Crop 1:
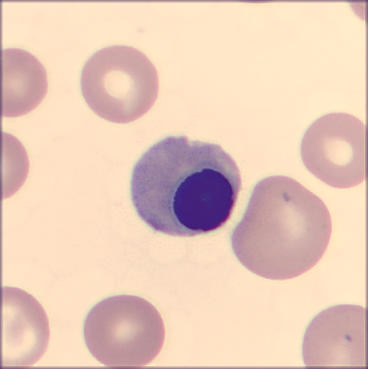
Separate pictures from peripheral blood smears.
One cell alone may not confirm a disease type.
Erythroblast.
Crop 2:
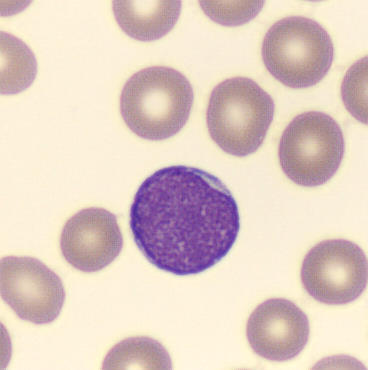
Undifferentiated blast.
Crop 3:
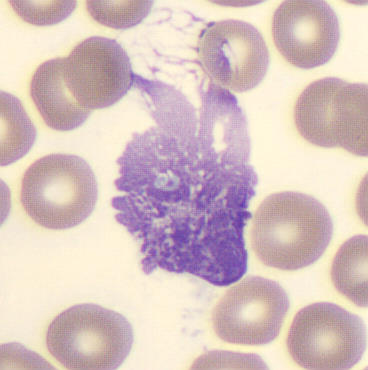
Lysed cell.
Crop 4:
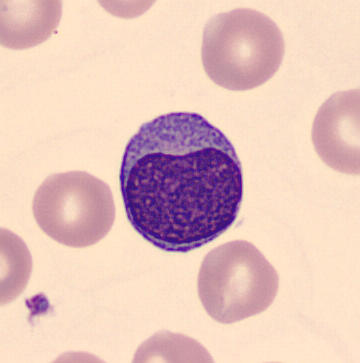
Marginal zone lymphoma cell.